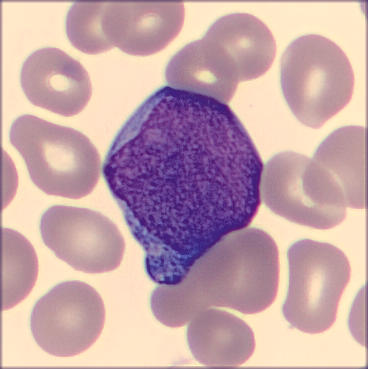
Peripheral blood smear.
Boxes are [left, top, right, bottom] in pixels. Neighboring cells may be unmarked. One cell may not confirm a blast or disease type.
Myeloblast: [101, 85, 261, 284]